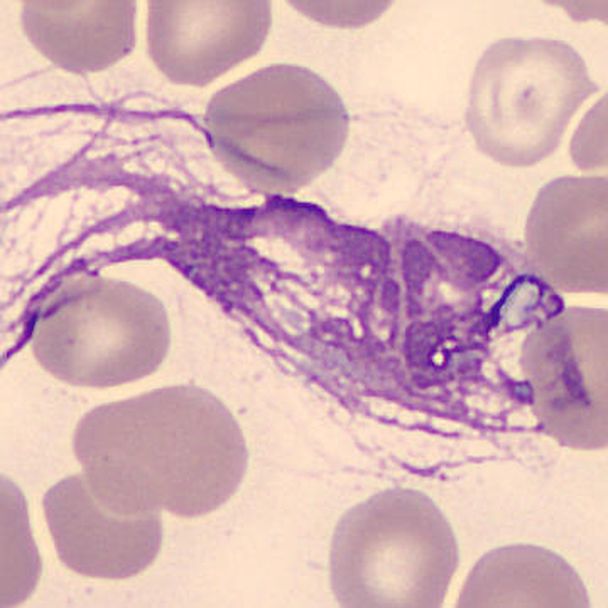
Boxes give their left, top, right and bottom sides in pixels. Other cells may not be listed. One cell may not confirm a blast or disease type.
Blood smear, cell morphology.
Lysed cell: left=215, top=181, right=535, bottom=445